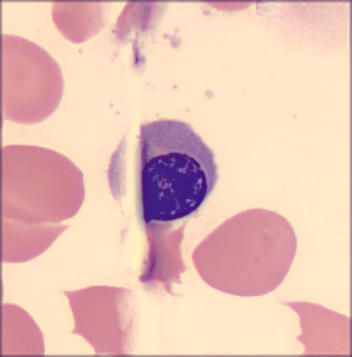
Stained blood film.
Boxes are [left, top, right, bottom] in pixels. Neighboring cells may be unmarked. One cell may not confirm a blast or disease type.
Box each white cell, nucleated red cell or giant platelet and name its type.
Erythroblast: [134, 114, 218, 295]